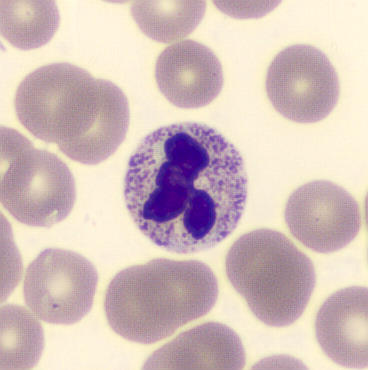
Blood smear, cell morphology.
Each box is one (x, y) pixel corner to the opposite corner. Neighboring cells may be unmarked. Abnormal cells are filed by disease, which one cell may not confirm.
(121, 119) to (250, 256): neutrophil